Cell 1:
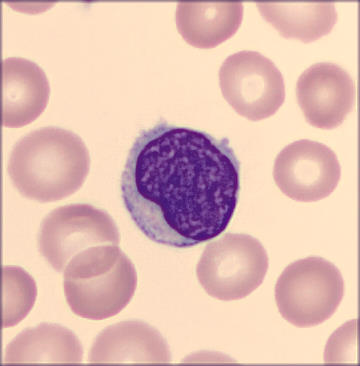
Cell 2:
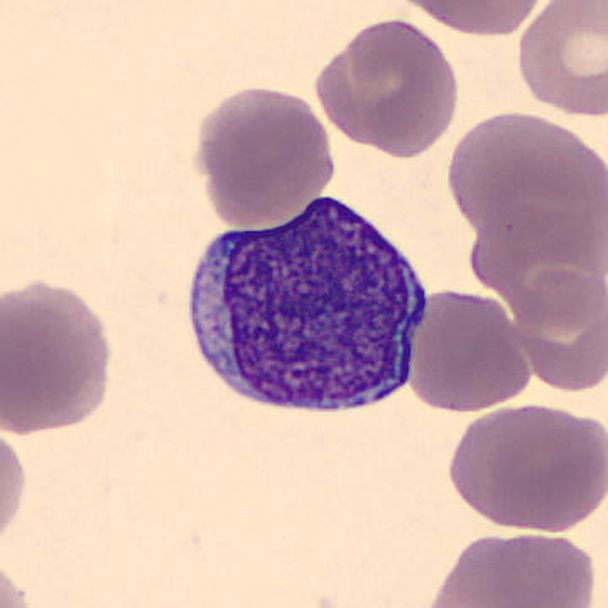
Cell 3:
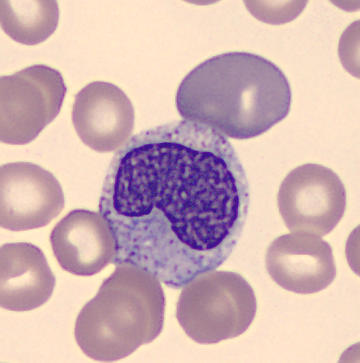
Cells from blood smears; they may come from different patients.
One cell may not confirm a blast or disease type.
Cell 1: lymphocyte
Cell 2: myeloblast
Cell 3: metamyelocyte